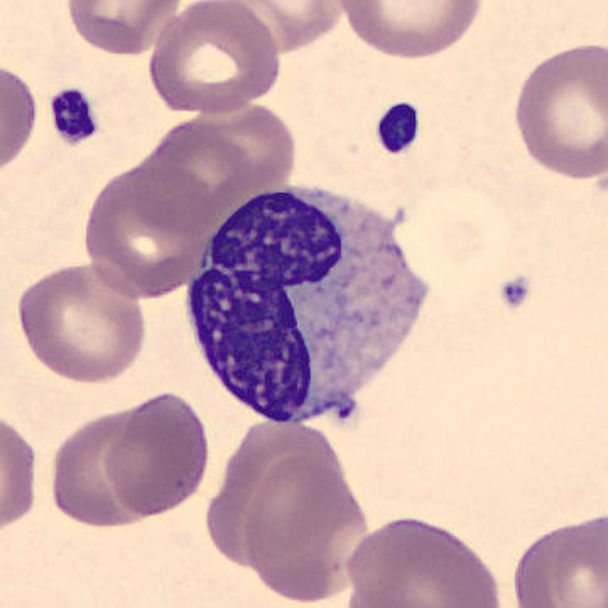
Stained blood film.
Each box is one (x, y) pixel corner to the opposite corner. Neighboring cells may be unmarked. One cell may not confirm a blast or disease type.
Neutrophil: (186, 184) to (427, 428)